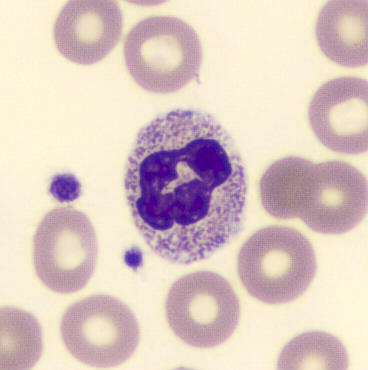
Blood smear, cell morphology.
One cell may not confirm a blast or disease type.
Cell type: neutrophil.